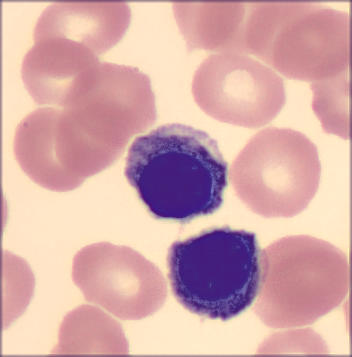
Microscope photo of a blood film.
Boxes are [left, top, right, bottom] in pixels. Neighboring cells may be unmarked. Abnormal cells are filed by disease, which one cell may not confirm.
[125, 120, 229, 222]: erythroblast
[168, 225, 264, 319]: erythroblast